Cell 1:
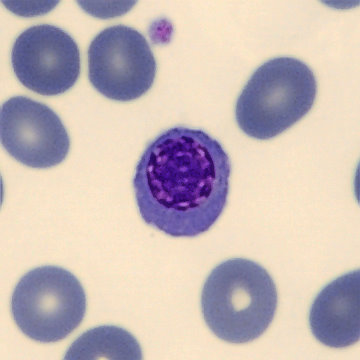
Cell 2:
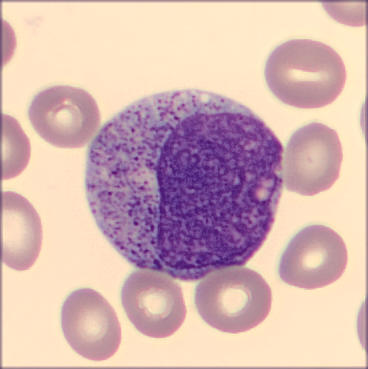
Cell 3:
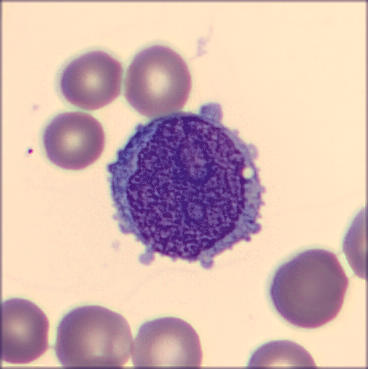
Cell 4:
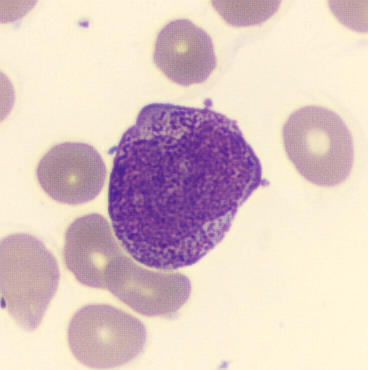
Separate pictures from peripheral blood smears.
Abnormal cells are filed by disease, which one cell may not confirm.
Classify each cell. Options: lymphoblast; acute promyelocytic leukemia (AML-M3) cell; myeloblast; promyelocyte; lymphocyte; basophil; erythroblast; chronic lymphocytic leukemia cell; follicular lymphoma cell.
Cell 1: erythroblast
Cell 2: promyelocyte
Cell 3: lymphoblast
Cell 4: acute promyelocytic leukemia (AML-M3) cell